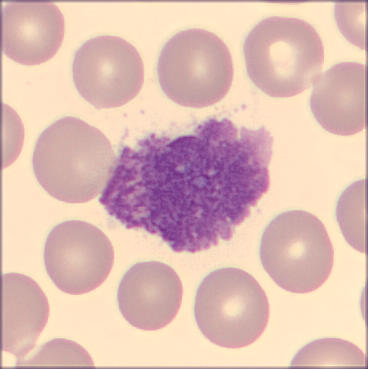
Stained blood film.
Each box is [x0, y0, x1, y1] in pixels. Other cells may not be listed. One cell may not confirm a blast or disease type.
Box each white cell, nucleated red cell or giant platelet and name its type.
Lysed cell: [97, 115, 272, 256]